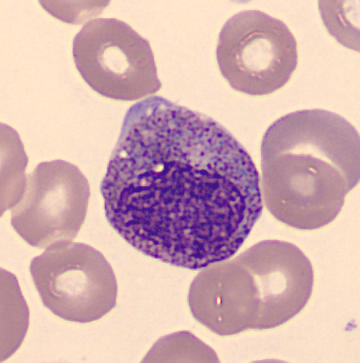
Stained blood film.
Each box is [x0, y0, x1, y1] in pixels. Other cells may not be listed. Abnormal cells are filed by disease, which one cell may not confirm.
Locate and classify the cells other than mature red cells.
Myelocyte: [97, 96, 263, 271]